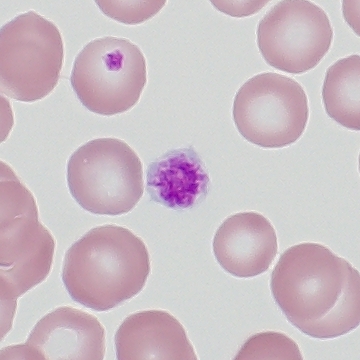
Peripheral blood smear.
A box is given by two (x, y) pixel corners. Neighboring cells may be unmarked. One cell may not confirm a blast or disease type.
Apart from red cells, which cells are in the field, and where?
Giant platelet: (143, 139)-(213, 212)